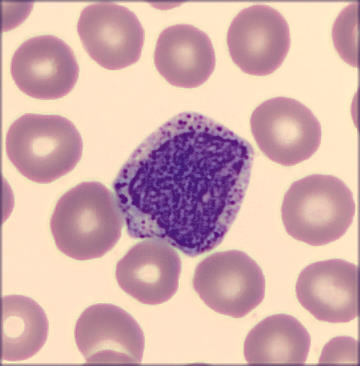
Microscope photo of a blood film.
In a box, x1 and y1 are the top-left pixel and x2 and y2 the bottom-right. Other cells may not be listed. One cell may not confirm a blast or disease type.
Myelocyte: x1=112 y1=110 x2=255 y2=258